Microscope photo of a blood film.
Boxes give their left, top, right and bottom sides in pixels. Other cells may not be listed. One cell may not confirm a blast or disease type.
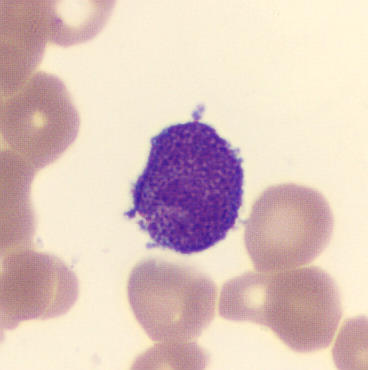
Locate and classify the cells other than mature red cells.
Acute promyelocytic leukemia (AML-M3) cell: left=128, top=117, right=247, bottom=257